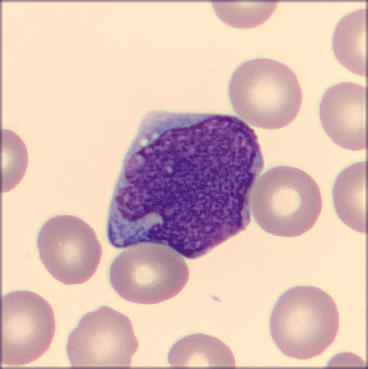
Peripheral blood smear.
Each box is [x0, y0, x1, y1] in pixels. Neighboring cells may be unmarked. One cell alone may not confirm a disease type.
Lymphoblast: [104, 106, 262, 260]